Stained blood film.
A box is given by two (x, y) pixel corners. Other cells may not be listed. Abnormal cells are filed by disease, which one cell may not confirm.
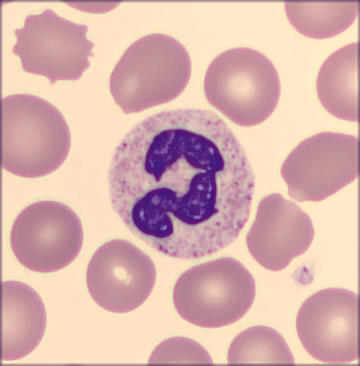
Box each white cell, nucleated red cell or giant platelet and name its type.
Neutrophil: (107, 107)-(255, 261)